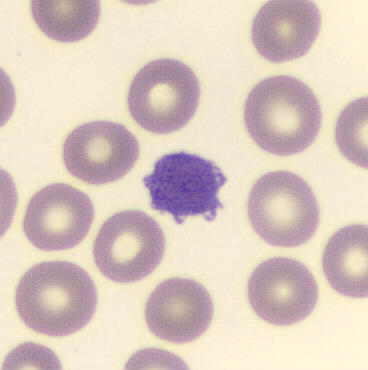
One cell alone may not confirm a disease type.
Blood smear, cell morphology.
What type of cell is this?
Giant platelet.